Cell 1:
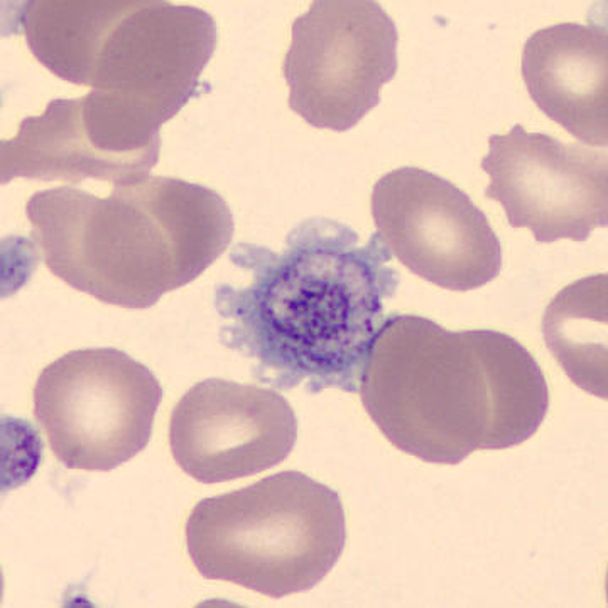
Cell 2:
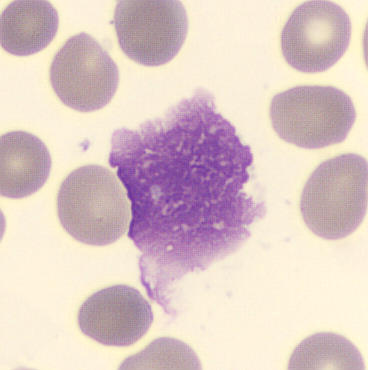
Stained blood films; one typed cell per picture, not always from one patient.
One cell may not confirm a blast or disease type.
Cell 1: giant platelet
Cell 2: lysed cell